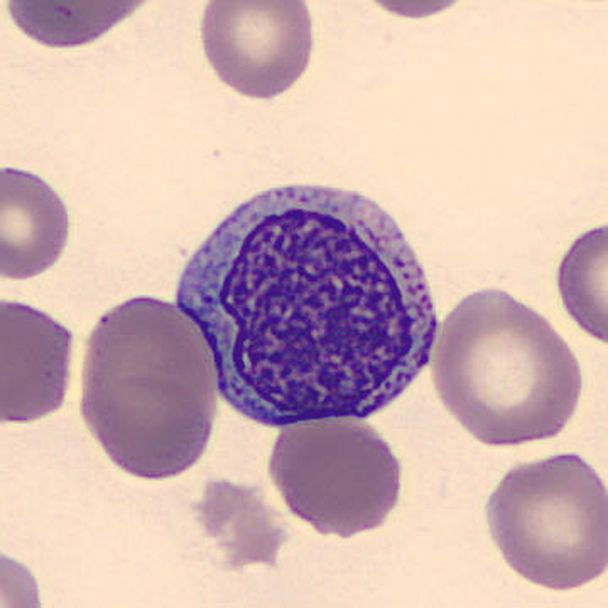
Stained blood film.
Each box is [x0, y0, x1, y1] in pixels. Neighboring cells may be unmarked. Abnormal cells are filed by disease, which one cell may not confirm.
[176, 181, 440, 429]: myelocyte